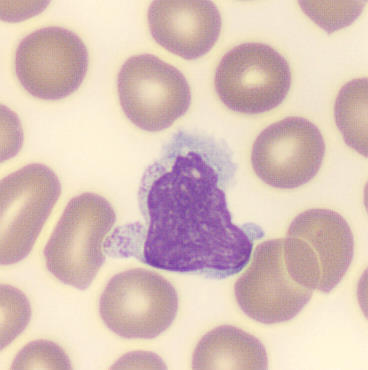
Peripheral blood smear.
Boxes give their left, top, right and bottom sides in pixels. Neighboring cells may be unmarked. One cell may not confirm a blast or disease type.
Large granular lymphocyte: left=131, top=124, right=253, bottom=283